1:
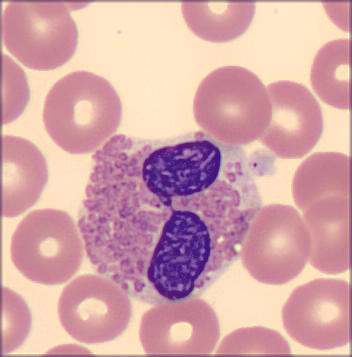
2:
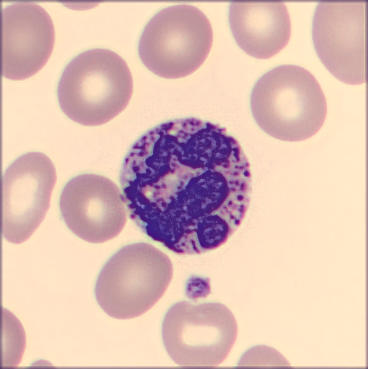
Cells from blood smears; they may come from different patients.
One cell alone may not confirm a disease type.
1: eosinophil
2: basophil